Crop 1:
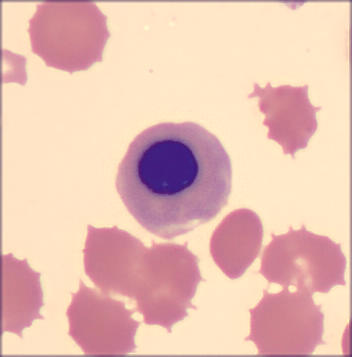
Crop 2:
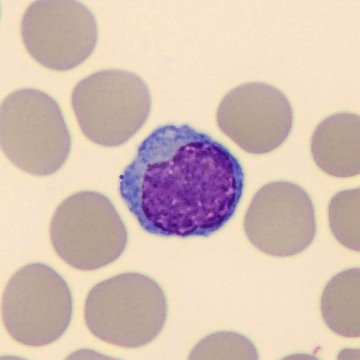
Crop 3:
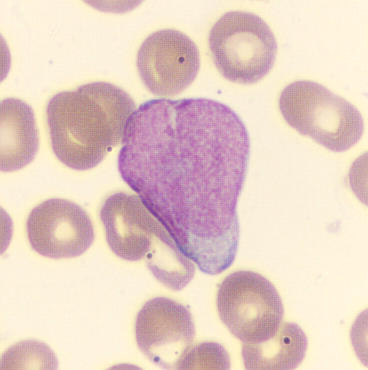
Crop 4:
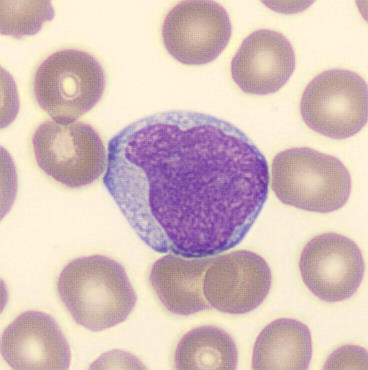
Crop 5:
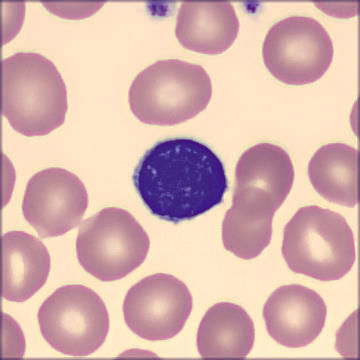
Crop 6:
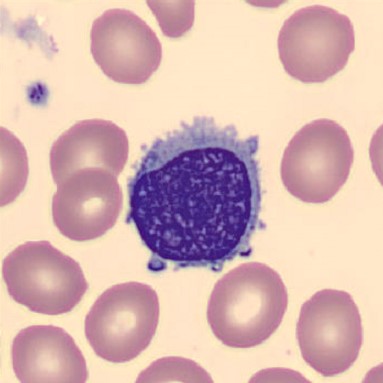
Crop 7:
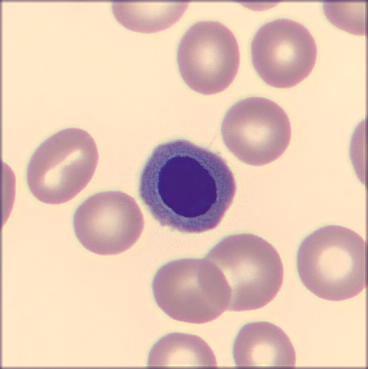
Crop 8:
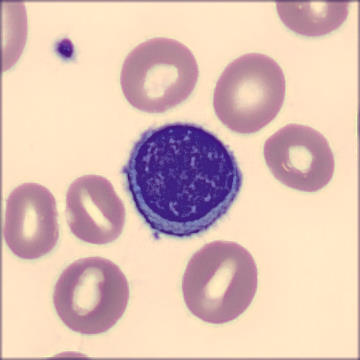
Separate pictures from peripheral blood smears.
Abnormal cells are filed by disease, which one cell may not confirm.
Crop 1: erythroblast
Crop 2: lymphocyte
Crop 3: acute promyelocytic leukemia (AML-M3) cell
Crop 4: monoblast
Crop 5: chronic lymphocytic leukemia cell
Crop 6: mantle cell lymphoma cell
Crop 7: erythroblast
Crop 8: mantle cell lymphoma cell